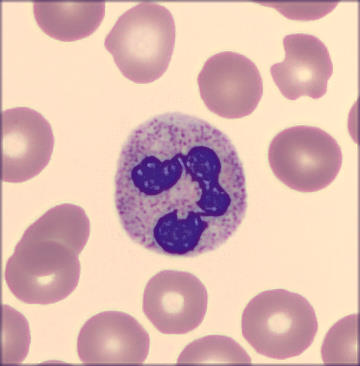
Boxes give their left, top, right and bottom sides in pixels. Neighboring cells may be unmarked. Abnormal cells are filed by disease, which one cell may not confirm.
Blood smear, cell morphology.
left=112, top=111, right=249, bottom=258: neutrophil